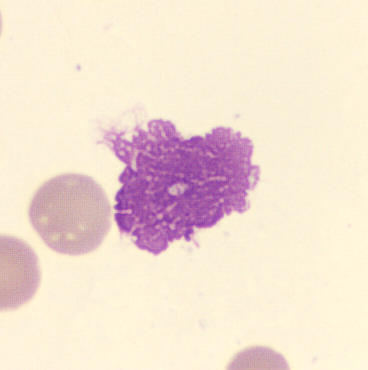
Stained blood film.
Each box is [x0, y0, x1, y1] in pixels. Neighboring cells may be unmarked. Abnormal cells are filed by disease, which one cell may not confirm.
[111, 117, 260, 258]: lysed cell